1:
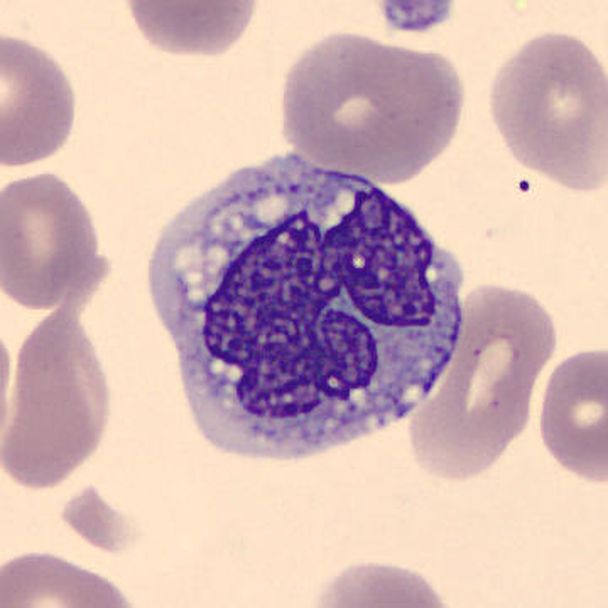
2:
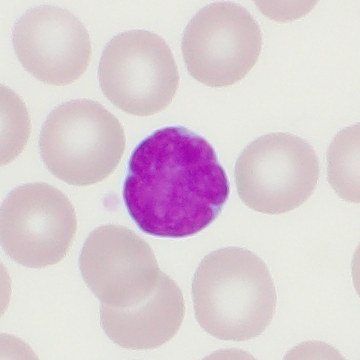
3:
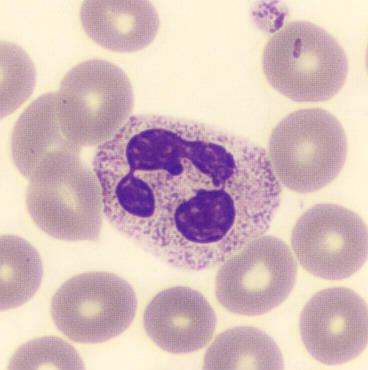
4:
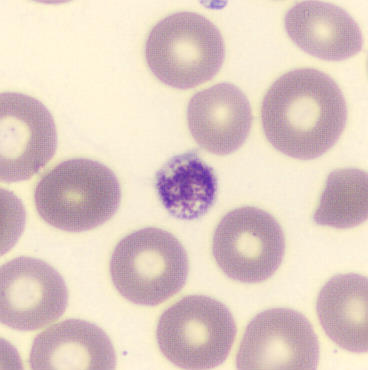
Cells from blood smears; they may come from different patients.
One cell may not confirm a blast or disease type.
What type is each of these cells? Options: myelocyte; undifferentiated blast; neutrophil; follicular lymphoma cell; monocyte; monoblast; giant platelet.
1: monocyte
2: follicular lymphoma cell
3: neutrophil
4: giant platelet